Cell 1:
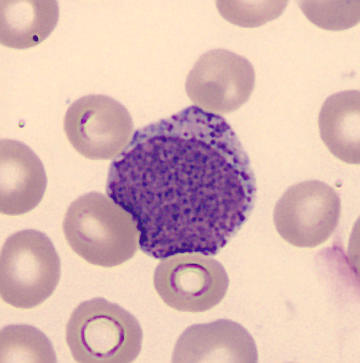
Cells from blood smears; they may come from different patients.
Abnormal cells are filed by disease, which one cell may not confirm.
Large granular lymphocyte.
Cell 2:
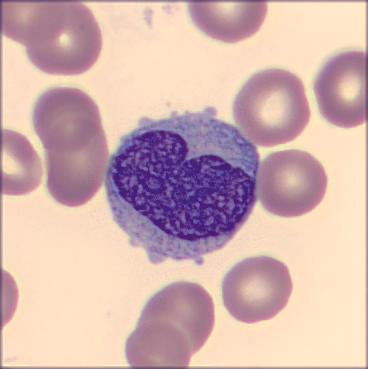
Monocyte.